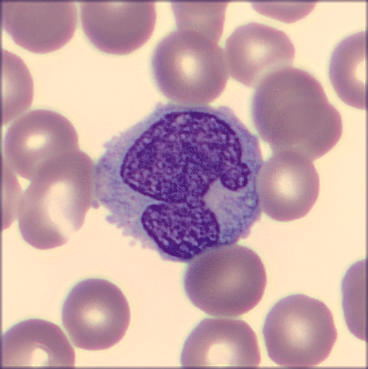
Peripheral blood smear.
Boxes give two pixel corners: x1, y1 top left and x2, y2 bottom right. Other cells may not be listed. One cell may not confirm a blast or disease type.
Monocyte: x1=93 y1=101 x2=264 y2=265